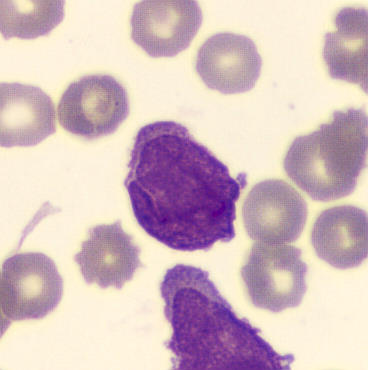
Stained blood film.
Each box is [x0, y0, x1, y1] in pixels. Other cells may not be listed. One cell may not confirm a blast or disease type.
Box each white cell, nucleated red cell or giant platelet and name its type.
Acute promyelocytic leukemia (AML-M3) cell: [123, 119, 243, 253]
Acute promyelocytic leukemia (AML-M3) cell: [137, 260, 248, 364]